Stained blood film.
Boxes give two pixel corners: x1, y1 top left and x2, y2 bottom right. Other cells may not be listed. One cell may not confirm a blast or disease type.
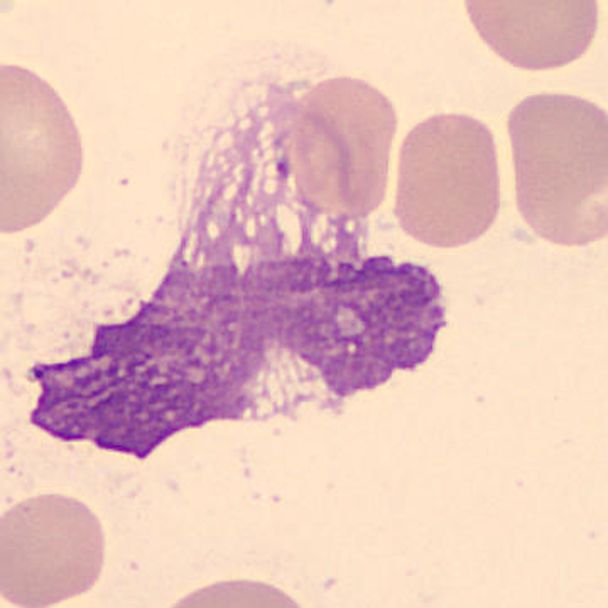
Lysed cell: x1=75 y1=153 x2=415 y2=481